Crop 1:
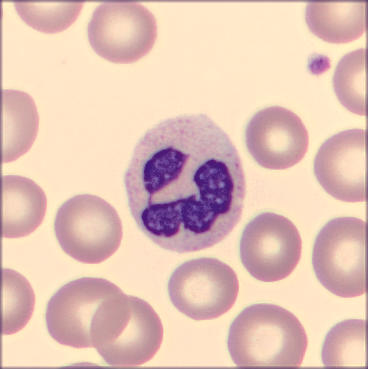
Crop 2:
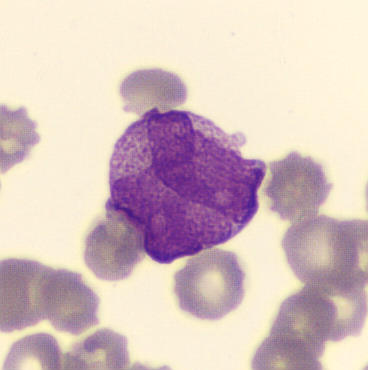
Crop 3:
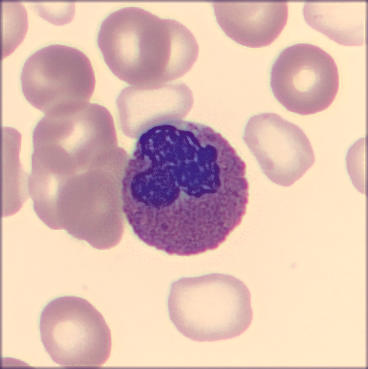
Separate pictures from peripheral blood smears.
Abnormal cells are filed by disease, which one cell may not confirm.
Crop 1: neutrophil
Crop 2: acute promyelocytic leukemia (AML-M3) cell
Crop 3: eosinophil